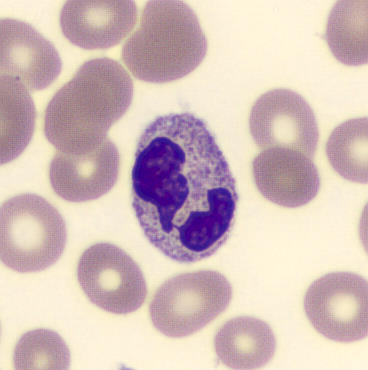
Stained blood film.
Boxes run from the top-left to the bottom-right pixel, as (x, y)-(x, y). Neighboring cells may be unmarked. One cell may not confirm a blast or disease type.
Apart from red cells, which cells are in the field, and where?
Neutrophil: (128, 109)-(241, 266)